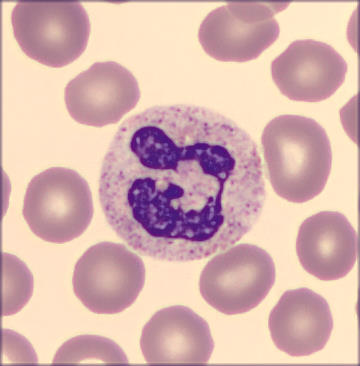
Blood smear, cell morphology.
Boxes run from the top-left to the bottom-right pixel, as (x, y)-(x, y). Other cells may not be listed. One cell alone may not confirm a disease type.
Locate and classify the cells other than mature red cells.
Neutrophil: (98, 100)-(266, 263)